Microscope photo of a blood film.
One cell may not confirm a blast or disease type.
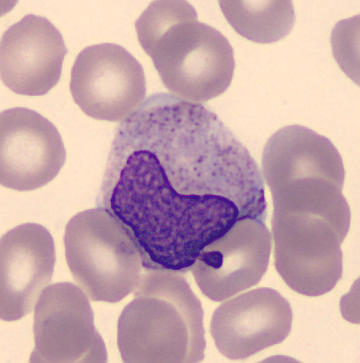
Classified as a metamyelocyte.